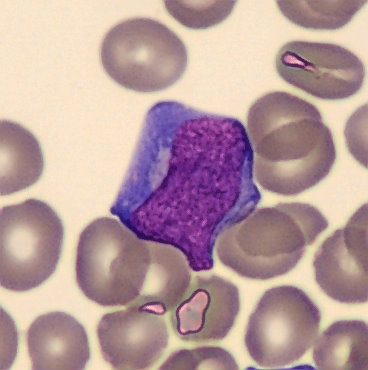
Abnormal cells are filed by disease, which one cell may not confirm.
Microscope photo of a blood film.
Cell type: undifferentiated blast.